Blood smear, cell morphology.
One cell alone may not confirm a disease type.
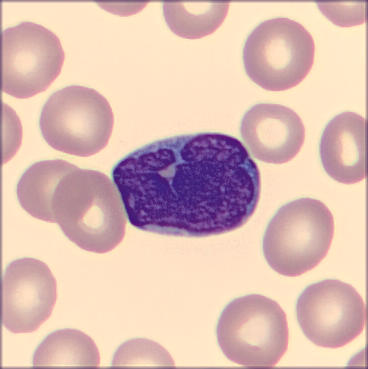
Cell type: lymphoblast.